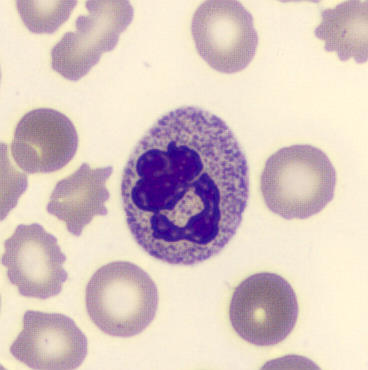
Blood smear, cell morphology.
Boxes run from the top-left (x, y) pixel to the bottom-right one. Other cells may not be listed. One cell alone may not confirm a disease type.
(117, 103) to (256, 269): neutrophil